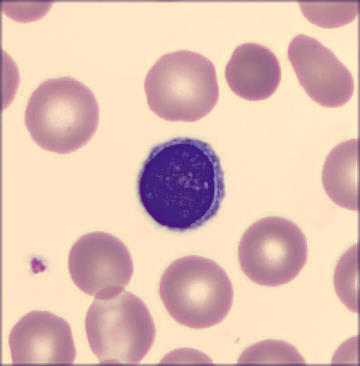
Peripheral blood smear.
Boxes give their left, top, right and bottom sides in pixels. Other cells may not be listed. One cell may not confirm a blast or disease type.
left=135, top=134, right=226, bottom=232: lymphocyte